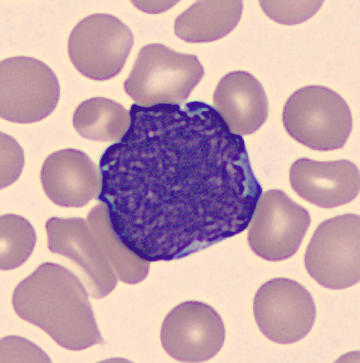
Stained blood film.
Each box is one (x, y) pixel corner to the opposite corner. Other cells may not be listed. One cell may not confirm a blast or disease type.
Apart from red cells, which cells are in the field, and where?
Lymphoblast: (96, 97) to (261, 263)